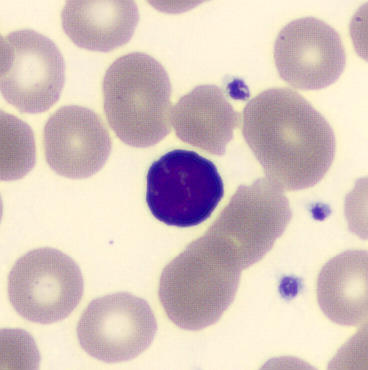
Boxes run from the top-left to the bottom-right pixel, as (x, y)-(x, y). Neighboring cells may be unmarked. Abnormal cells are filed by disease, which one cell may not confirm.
Peripheral blood smear.
(140, 146)-(227, 229): chronic lymphocytic leukemia cell